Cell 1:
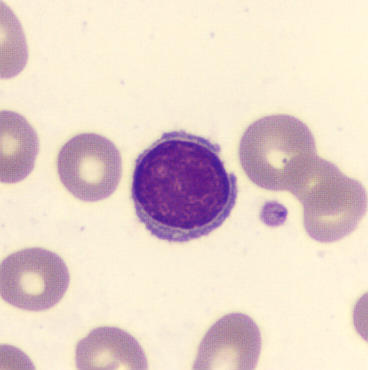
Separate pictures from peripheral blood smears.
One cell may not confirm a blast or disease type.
Lymphocyte.
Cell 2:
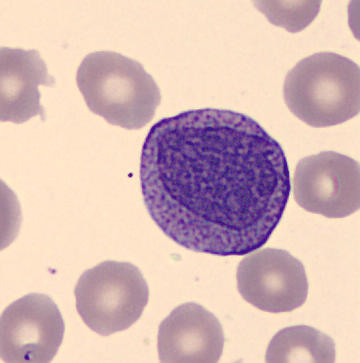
Acute promyelocytic leukemia (AML-M3) cell.
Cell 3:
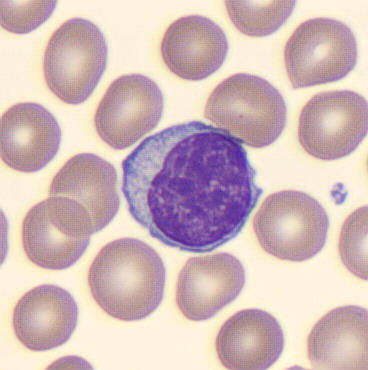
Chronic lymphocytic leukemia cell.
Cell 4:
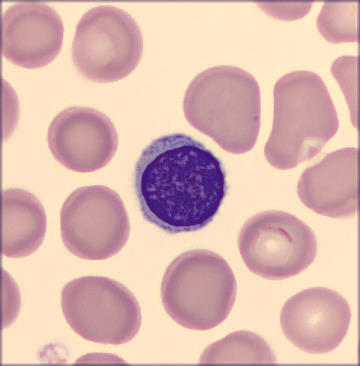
Lymphocyte.
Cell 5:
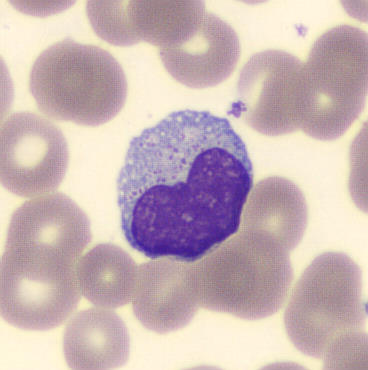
Large granular lymphocyte.
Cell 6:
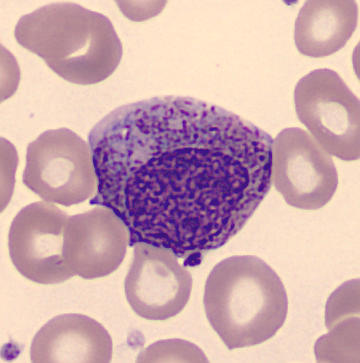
Promyelocyte.
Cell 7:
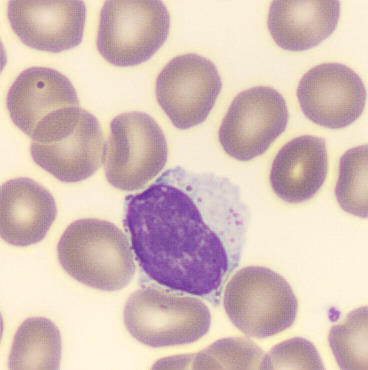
Large granular lymphocyte.
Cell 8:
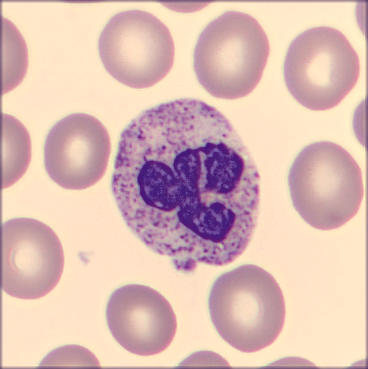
Neutrophil.